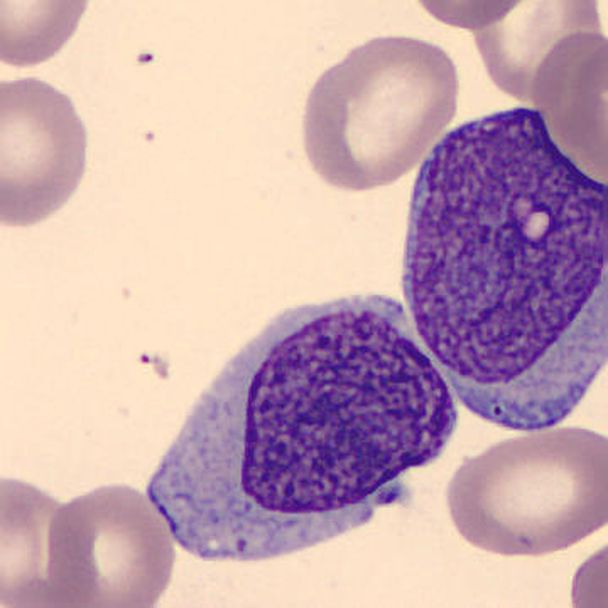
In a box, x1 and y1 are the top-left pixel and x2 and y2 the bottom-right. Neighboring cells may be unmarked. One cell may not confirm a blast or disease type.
Peripheral blood smear.
Hyperbasophilic/activated lymphocyte: x1=148 y1=292 x2=452 y2=566
Lymphocyte: x1=396 y1=110 x2=608 y2=431